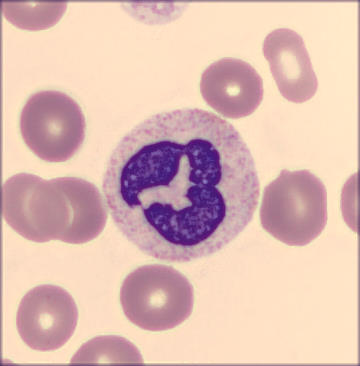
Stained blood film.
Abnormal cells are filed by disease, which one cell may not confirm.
Neutrophil.